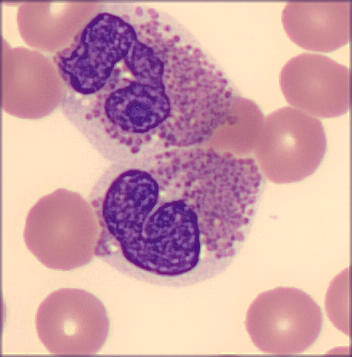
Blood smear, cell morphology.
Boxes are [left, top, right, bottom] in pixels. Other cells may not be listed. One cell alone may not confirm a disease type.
3 cells are marked: eosinophil (3).
Eosinophil: [54, 3, 229, 162]
Eosinophil: [68, 2, 263, 296]
Eosinophil: [91, 151, 252, 284]